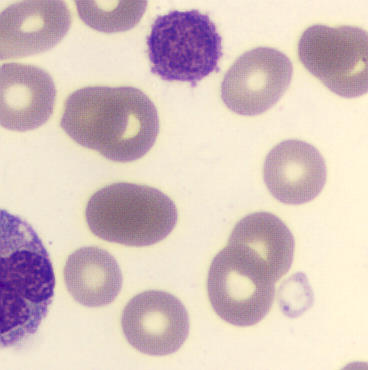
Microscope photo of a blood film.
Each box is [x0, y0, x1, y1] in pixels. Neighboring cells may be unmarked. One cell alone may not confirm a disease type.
[145, 6, 223, 83]: giant platelet